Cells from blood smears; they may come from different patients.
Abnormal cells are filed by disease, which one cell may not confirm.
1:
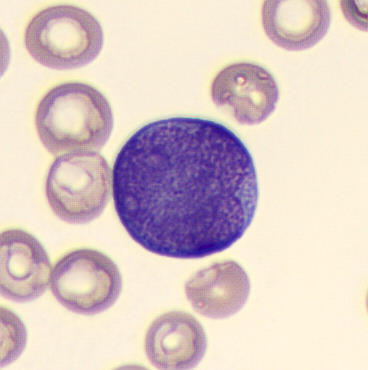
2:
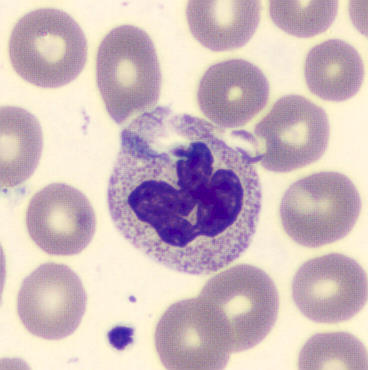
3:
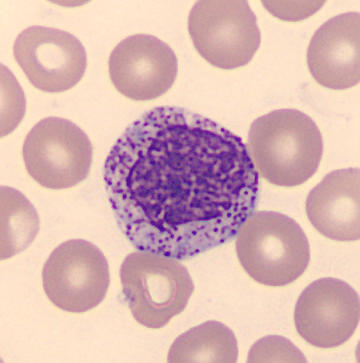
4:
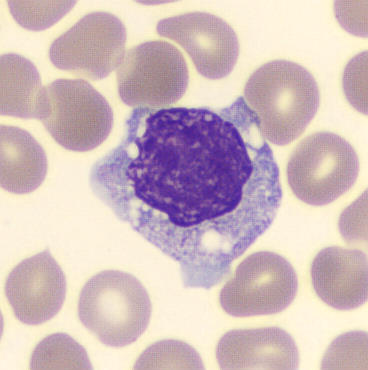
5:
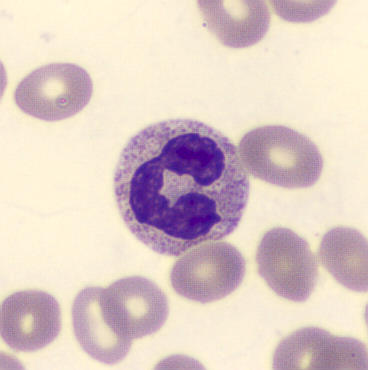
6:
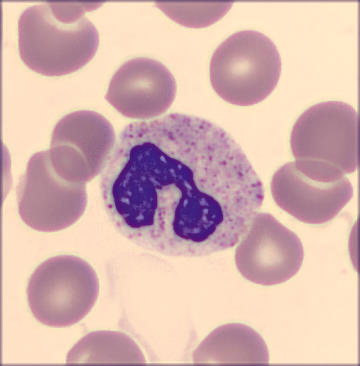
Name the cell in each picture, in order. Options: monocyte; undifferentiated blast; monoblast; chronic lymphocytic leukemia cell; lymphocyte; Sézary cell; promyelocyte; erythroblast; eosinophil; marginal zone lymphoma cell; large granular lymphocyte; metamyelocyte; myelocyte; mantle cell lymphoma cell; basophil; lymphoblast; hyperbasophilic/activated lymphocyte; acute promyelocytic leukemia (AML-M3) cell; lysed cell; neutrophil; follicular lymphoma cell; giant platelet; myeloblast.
1: acute promyelocytic leukemia (AML-M3) cell
2: neutrophil
3: myelocyte
4: monocyte
5: neutrophil
6: neutrophil